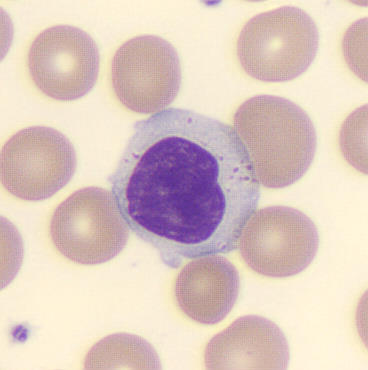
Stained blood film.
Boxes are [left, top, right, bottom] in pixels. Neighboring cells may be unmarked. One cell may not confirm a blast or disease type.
Large granular lymphocyte: [106, 106, 260, 268]